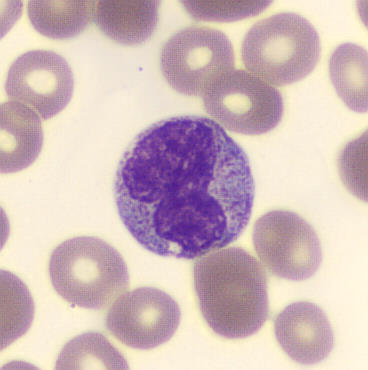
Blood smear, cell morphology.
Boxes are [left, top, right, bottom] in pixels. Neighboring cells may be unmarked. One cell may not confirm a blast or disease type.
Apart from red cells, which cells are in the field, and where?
Metamyelocyte: [111, 113, 258, 263]